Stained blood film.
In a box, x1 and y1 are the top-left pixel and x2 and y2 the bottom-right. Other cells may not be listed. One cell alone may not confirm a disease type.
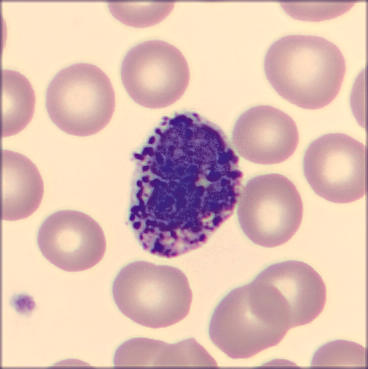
Basophil: x1=126 y1=108 x2=243 y2=257